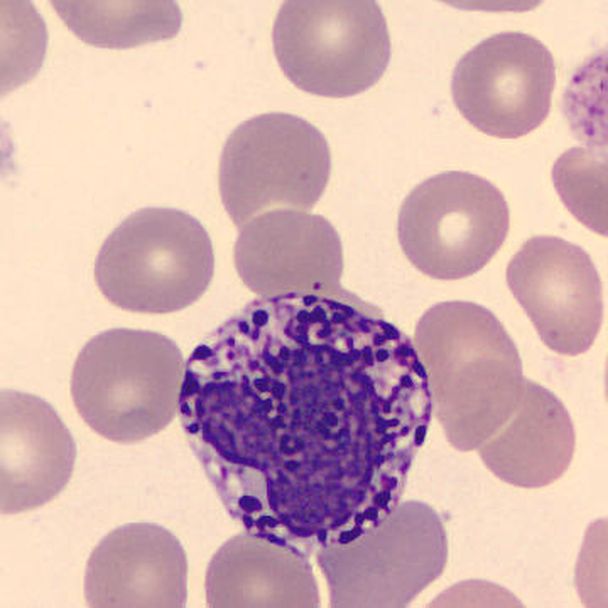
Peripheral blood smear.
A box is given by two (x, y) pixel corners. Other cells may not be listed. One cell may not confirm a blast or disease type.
Basophil: (175, 282)-(434, 552)